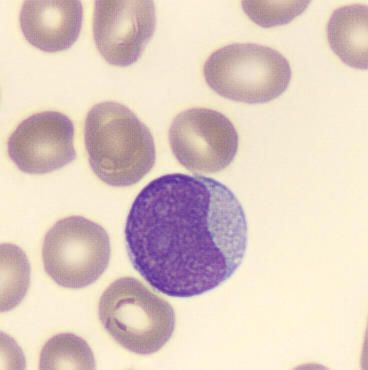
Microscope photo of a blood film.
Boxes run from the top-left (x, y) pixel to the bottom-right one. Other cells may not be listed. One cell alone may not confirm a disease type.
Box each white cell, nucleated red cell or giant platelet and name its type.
Undifferentiated blast: (122, 169) to (250, 299)